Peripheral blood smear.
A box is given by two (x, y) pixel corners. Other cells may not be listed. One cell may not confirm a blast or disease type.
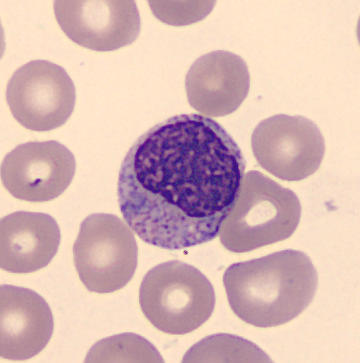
Myelocyte: (115, 112)-(245, 254)